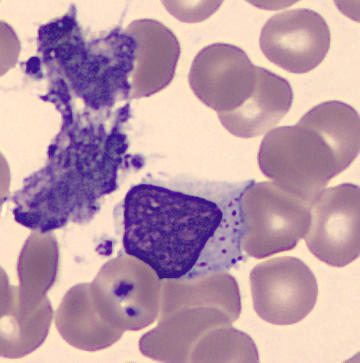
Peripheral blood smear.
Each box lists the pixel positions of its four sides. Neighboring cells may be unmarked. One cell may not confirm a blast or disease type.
Large granular lymphocyte: left=120, top=172, right=243, bottom=280